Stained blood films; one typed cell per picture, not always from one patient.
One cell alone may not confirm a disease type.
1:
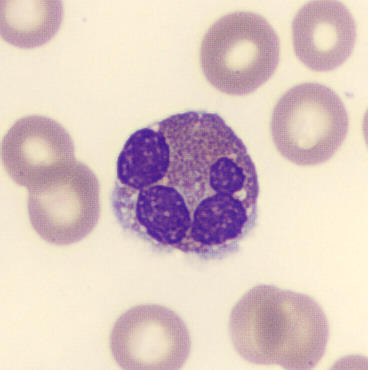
Eosinophil.
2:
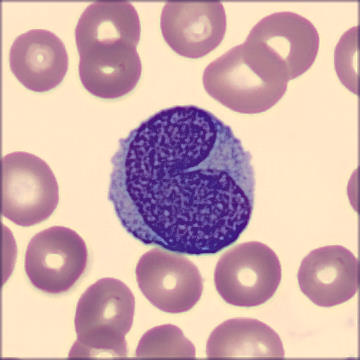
Acute promyelocytic leukemia (AML-M3) cell.
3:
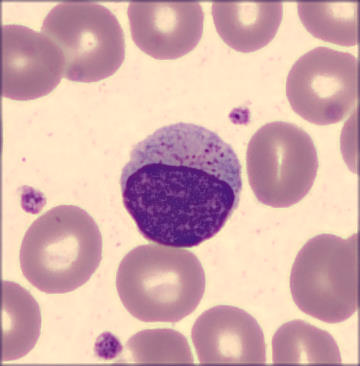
Large granular lymphocyte.
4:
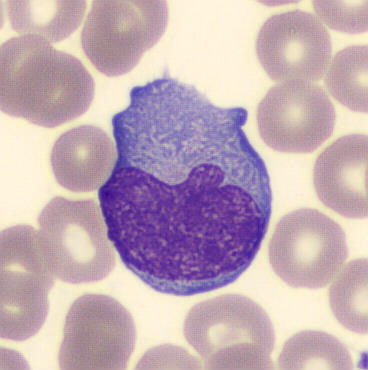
Hyperbasophilic/activated lymphocyte.